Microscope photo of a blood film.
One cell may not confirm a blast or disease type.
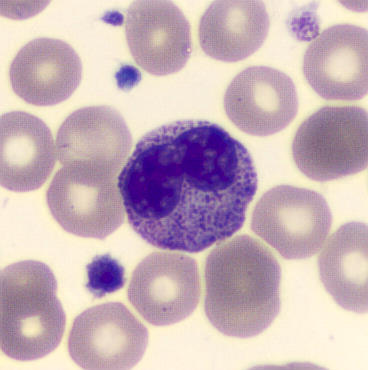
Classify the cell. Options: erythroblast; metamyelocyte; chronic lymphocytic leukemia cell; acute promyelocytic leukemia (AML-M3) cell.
This is a metamyelocyte.